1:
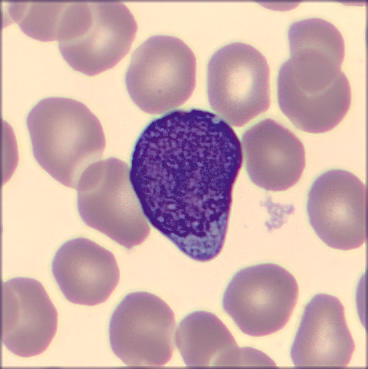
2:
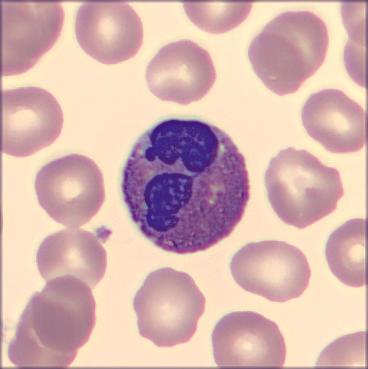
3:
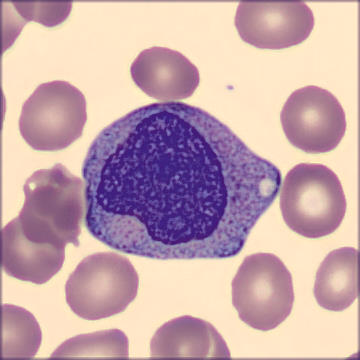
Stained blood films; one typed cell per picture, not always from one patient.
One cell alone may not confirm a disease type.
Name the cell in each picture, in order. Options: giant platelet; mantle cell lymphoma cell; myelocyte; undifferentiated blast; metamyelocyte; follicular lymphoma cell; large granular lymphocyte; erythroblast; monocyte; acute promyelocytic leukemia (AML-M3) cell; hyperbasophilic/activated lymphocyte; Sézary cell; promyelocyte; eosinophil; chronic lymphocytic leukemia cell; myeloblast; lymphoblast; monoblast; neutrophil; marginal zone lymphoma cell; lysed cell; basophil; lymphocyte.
1: myeloblast
2: eosinophil
3: acute promyelocytic leukemia (AML-M3) cell